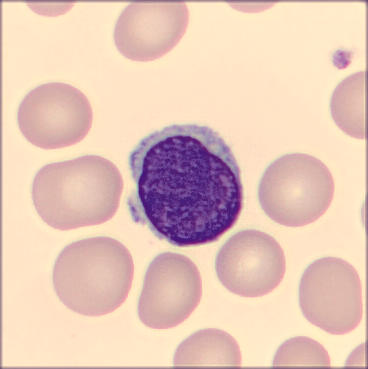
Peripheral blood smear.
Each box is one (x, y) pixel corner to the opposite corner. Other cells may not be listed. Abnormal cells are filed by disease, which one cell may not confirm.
Sézary cell: (128, 121) to (243, 247)